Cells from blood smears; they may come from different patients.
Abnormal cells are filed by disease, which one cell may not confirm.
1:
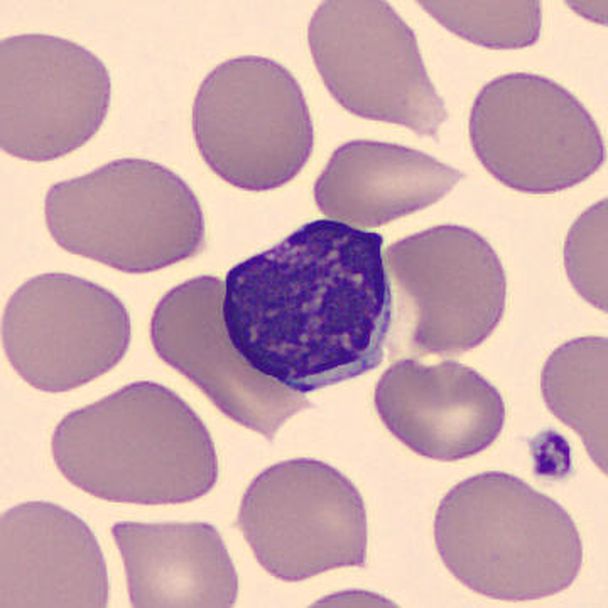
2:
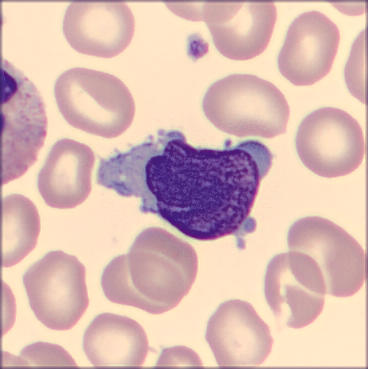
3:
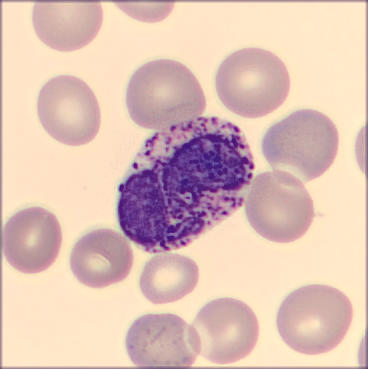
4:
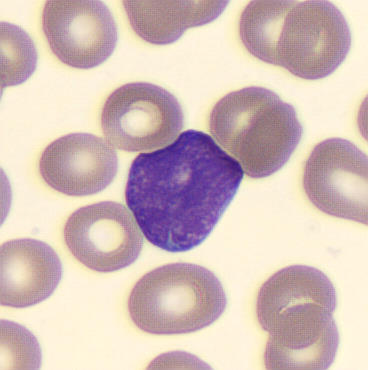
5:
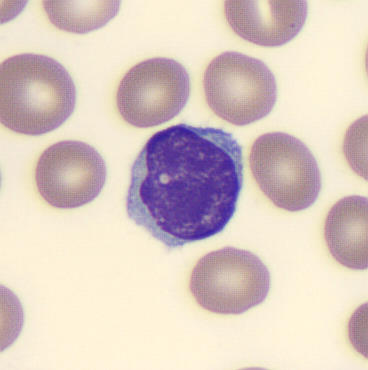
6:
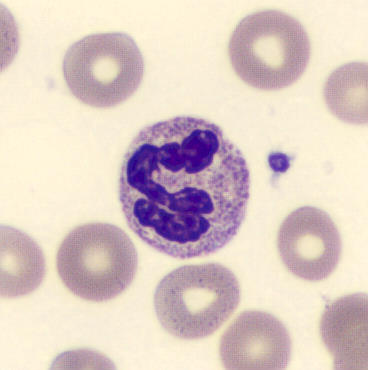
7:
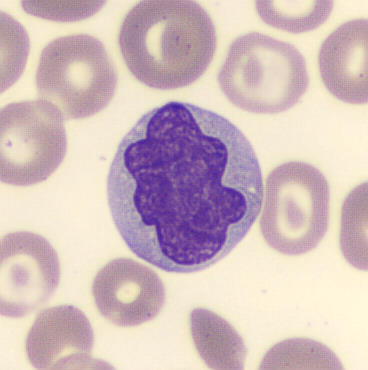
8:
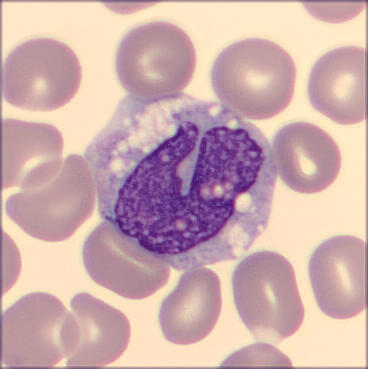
1: chronic lymphocytic leukemia cell
2: Sézary cell
3: basophil
4: lymphoblast
5: chronic lymphocytic leukemia cell
6: neutrophil
7: monocyte
8: monocyte